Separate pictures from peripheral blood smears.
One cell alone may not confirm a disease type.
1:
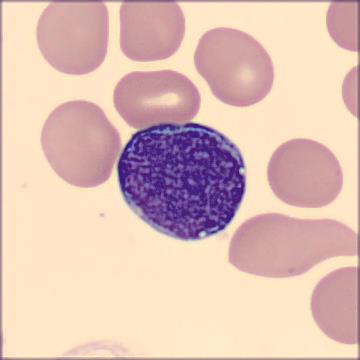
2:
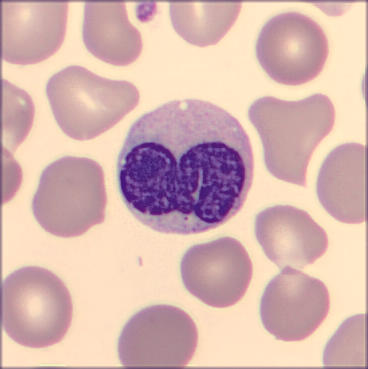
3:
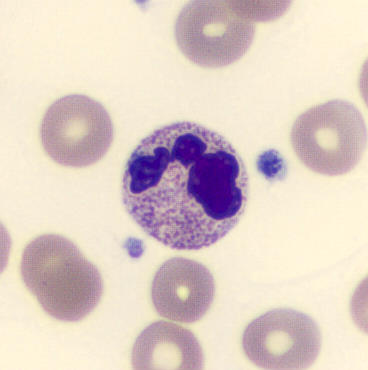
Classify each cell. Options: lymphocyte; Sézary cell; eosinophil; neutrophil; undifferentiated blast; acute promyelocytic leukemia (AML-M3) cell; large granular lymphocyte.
1: undifferentiated blast
2: neutrophil
3: neutrophil